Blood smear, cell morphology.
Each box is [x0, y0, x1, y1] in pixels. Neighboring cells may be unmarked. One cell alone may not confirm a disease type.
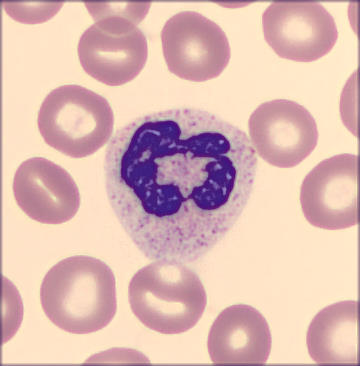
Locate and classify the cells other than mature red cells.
Neutrophil: [101, 105, 254, 263]